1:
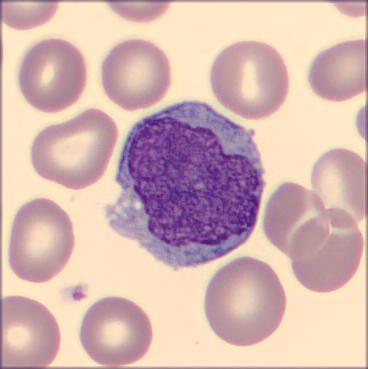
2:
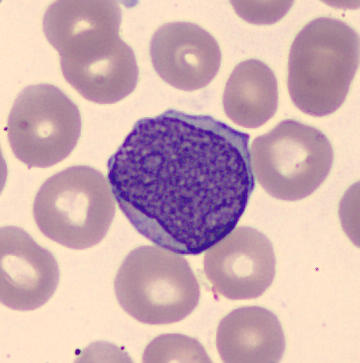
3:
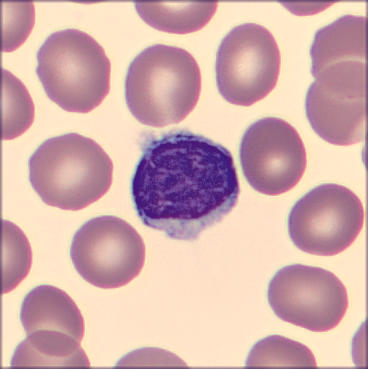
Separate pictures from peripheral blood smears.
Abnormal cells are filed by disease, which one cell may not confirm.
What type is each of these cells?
1: monocyte
2: myeloblast
3: lymphocyte